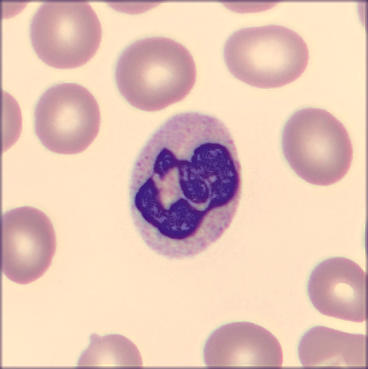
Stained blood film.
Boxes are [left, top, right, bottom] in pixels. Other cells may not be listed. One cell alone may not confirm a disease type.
Neutrophil: [128, 110, 243, 260]